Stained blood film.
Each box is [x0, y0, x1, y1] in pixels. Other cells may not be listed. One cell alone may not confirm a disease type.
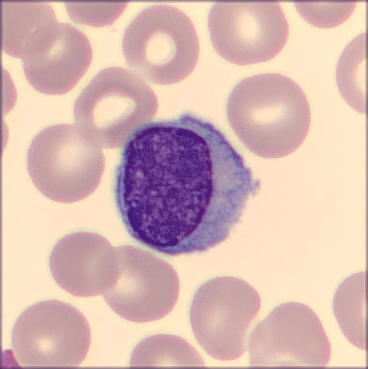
Chronic lymphocytic leukemia cell: [110, 112, 252, 258]